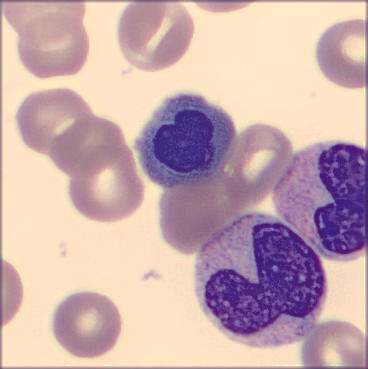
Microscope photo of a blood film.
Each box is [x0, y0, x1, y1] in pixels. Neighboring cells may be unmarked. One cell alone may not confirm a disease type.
Erythroblast: [133, 89, 235, 189]
Monocyte: [185, 203, 296, 348]
Neutrophil: [253, 118, 364, 265]
3 cells are marked: erythroblast (1), monocyte (1) and neutrophil (1).